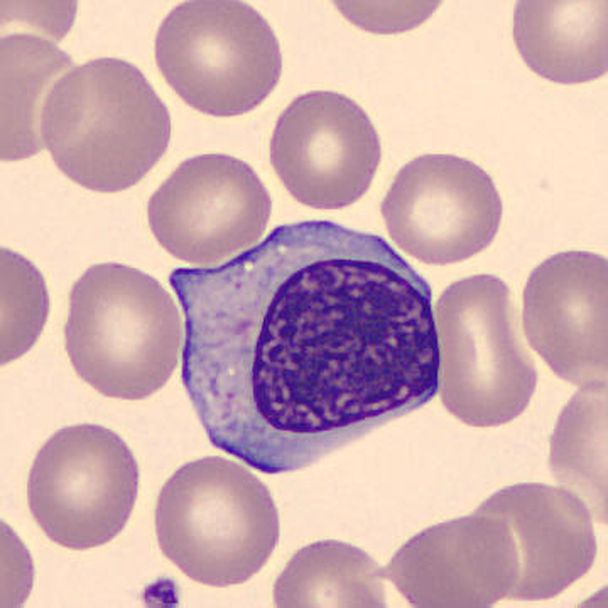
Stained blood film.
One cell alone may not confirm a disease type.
Marginal zone lymphoma cell.